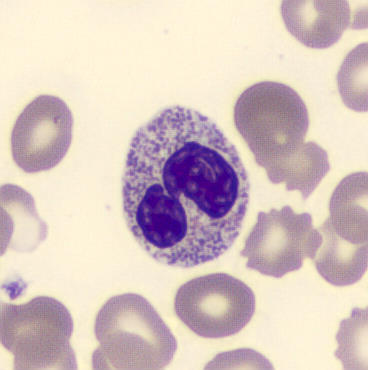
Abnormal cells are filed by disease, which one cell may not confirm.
Blood smear, cell morphology.
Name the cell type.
The cell is a neutrophil.